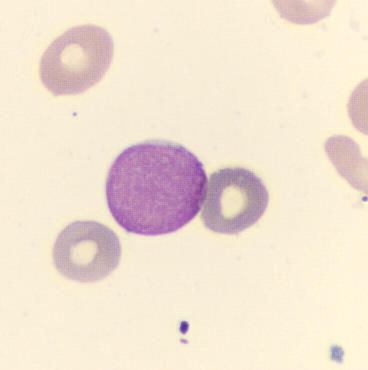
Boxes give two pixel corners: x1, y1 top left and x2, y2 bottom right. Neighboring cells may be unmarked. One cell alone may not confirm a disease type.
Peripheral blood smear.
Lymphoblast: x1=105 y1=137 x2=205 y2=238